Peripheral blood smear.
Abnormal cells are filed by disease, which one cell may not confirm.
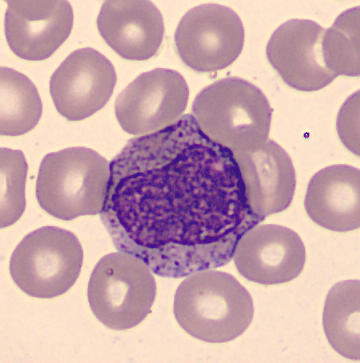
Myelocyte.